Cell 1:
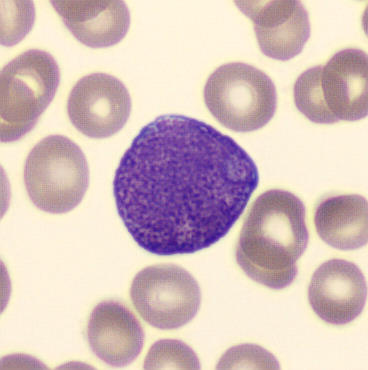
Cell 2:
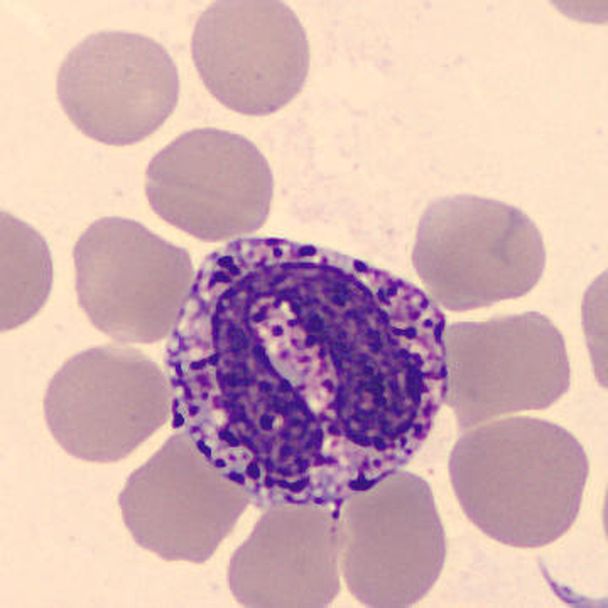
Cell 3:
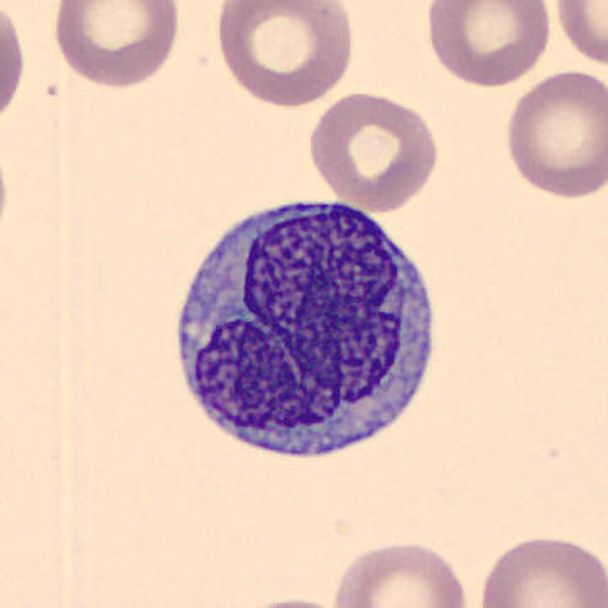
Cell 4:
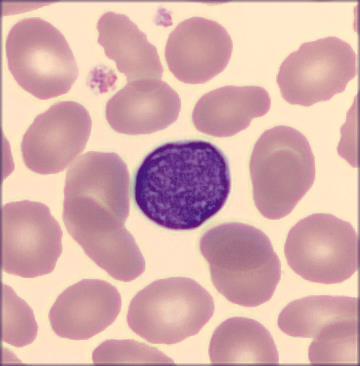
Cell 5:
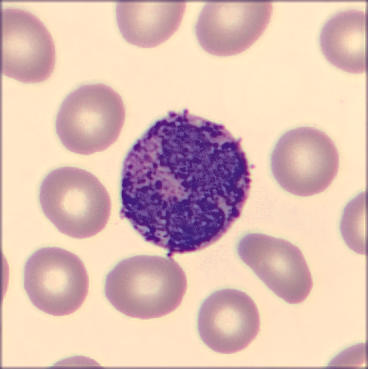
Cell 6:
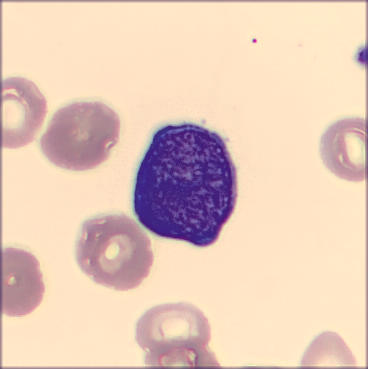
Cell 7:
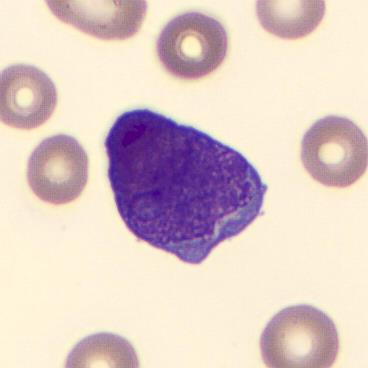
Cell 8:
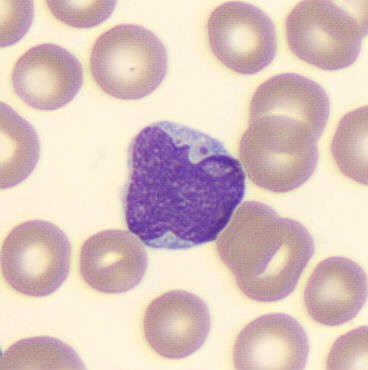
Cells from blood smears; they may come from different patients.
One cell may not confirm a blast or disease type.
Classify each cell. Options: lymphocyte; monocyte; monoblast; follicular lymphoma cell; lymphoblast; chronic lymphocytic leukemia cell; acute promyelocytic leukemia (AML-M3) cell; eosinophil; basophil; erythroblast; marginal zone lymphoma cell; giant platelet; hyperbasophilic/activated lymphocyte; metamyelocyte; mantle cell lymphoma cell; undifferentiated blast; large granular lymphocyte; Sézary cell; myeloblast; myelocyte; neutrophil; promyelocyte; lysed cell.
Cell 1: acute promyelocytic leukemia (AML-M3) cell
Cell 2: basophil
Cell 3: monocyte
Cell 4: lymphoblast
Cell 5: basophil
Cell 6: lymphoblast
Cell 7: acute promyelocytic leukemia (AML-M3) cell
Cell 8: lymphoblast